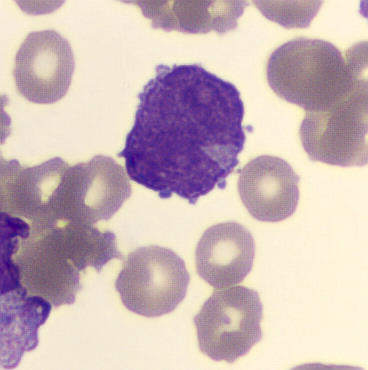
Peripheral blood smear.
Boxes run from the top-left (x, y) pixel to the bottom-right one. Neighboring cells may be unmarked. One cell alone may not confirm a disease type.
(119, 62) to (248, 204): acute promyelocytic leukemia (AML-M3) cell